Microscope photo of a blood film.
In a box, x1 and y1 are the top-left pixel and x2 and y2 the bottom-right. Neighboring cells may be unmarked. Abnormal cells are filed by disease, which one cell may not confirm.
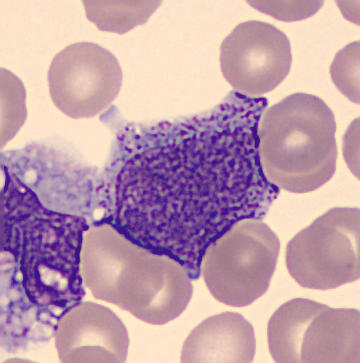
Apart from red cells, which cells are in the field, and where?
Monocyte: x1=0 y1=134 x2=100 y2=323
Promyelocyte: x1=102 y1=92 x2=276 y2=279